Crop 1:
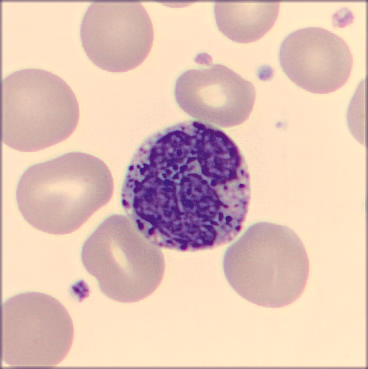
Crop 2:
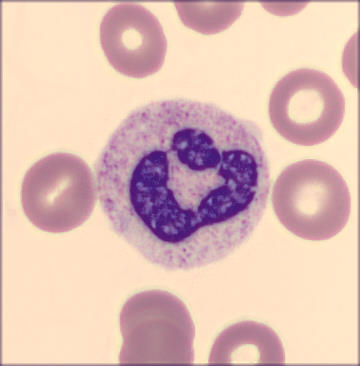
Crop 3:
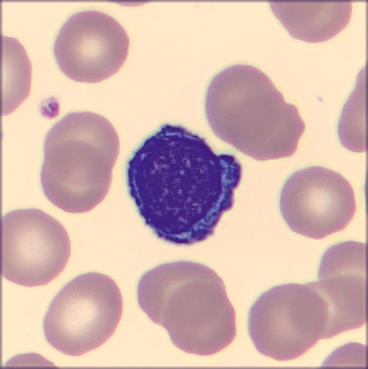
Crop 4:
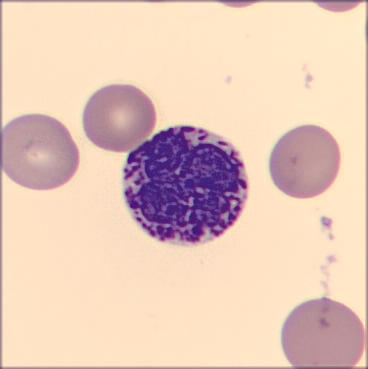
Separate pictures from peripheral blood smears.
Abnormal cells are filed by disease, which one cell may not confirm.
Crop 1: basophil
Crop 2: neutrophil
Crop 3: lymphocyte
Crop 4: basophil